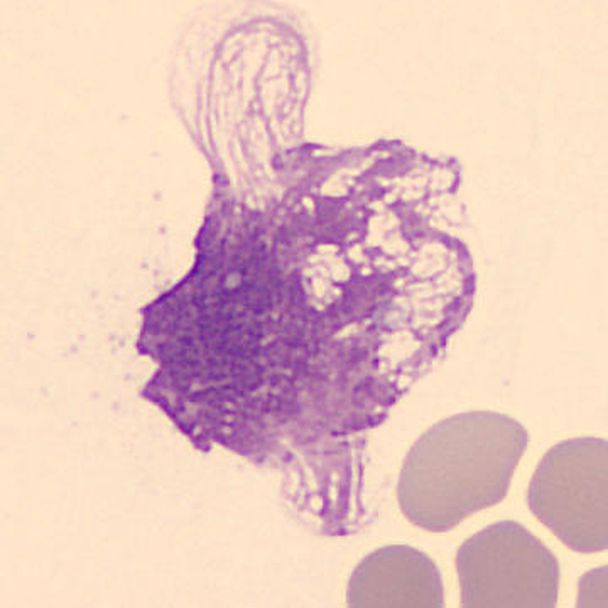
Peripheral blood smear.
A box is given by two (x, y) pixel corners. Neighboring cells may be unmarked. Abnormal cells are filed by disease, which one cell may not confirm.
(141, 135)-(478, 490): lysed cell